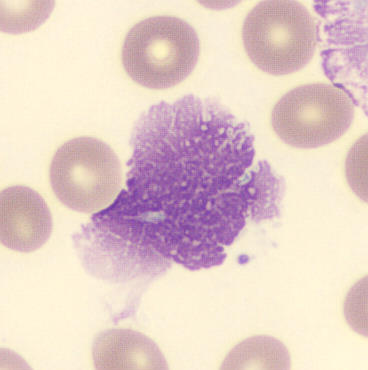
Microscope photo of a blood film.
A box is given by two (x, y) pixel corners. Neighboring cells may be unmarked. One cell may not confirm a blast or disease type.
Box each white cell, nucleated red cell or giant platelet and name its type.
Lysed cell: (82, 92)-(279, 281)